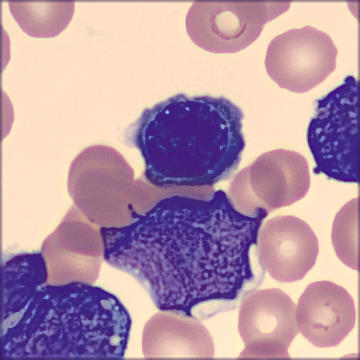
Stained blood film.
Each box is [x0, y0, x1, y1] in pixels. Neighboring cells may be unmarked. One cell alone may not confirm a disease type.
Erythroblast: [104, 90, 244, 173]
Lymphoblast: [105, 185, 260, 320]